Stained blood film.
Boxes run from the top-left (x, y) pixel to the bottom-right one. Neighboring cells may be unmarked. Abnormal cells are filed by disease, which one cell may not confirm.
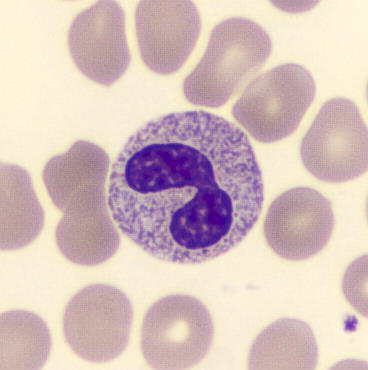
(106, 108) to (266, 267): neutrophil